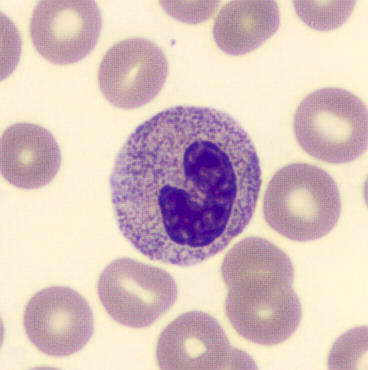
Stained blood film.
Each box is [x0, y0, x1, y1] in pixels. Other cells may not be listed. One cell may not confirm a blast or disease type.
[108, 103, 264, 268]: neutrophil